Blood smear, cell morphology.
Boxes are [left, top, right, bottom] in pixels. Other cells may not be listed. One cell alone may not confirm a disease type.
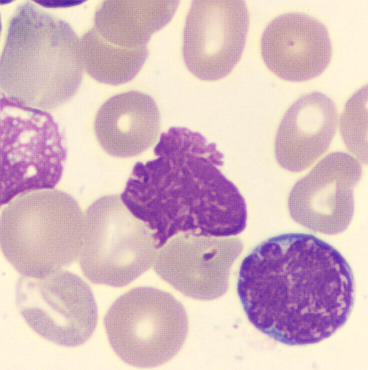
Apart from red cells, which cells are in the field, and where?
Lysed cell: [123, 125, 247, 249]
Chronic lymphocytic leukemia cell: [231, 232, 357, 341]